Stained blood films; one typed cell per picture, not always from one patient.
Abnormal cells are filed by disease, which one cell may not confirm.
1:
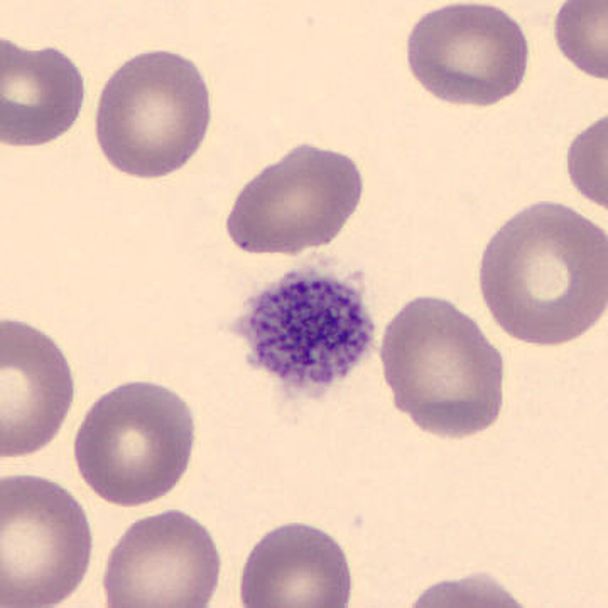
Giant platelet.
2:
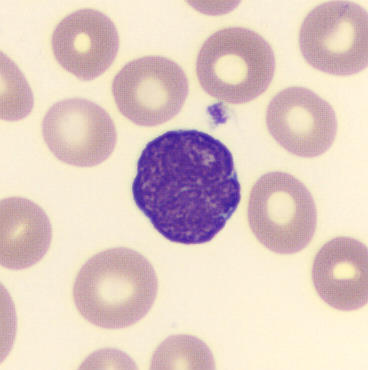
Mantle cell lymphoma cell.
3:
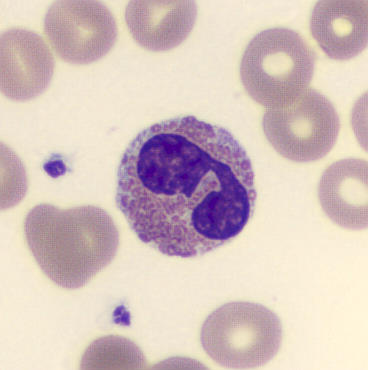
Eosinophil.
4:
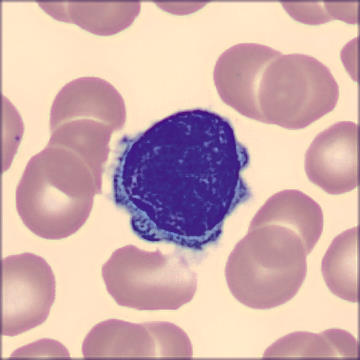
Sézary cell.